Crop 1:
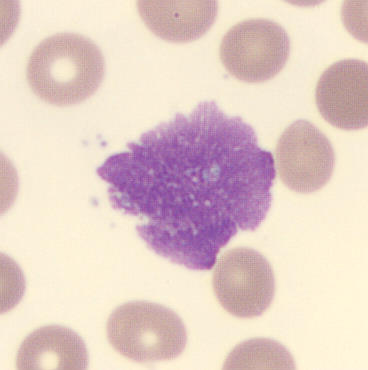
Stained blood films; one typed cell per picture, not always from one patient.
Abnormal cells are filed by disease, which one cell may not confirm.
Lysed cell.
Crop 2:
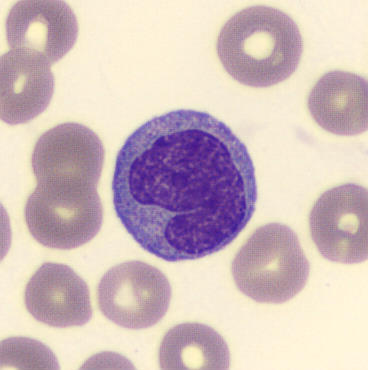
Monocyte.
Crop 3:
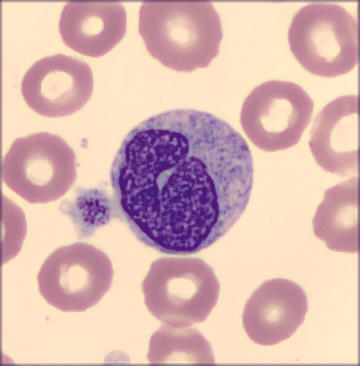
Monocyte.
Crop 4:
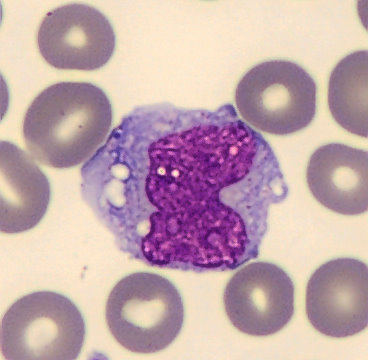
Monocyte.
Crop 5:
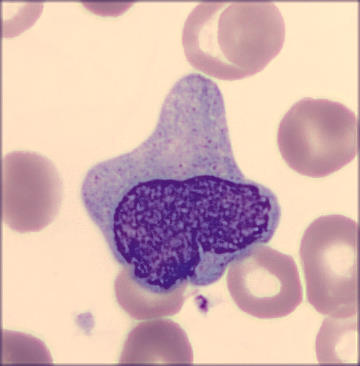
Monocyte.
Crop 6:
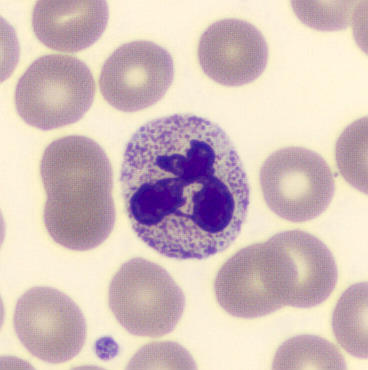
Neutrophil.